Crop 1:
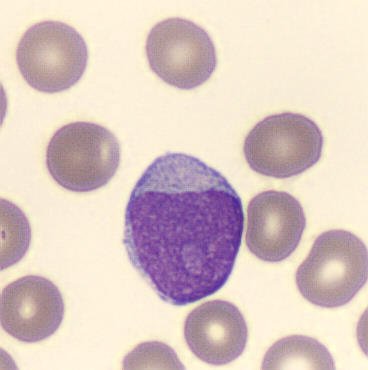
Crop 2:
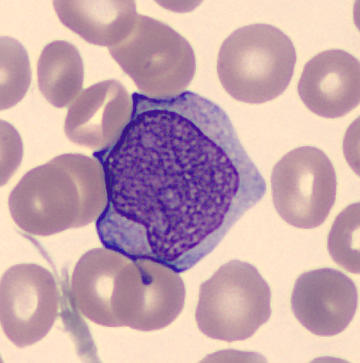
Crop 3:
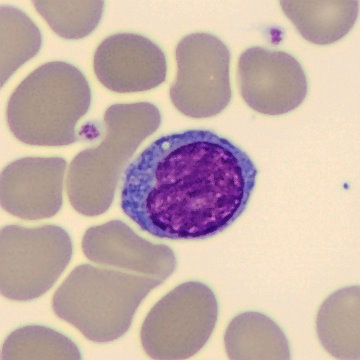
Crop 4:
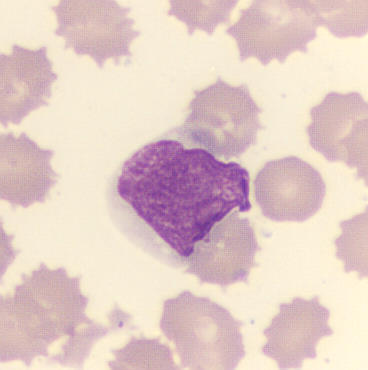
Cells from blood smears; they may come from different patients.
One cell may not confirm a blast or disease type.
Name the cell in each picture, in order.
Crop 1: undifferentiated blast
Crop 2: myeloblast
Crop 3: lymphocyte
Crop 4: undifferentiated blast